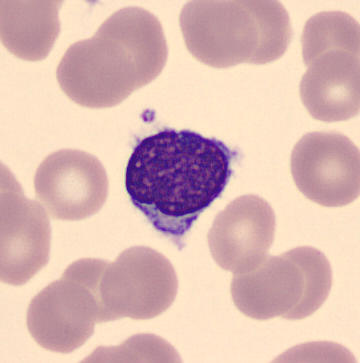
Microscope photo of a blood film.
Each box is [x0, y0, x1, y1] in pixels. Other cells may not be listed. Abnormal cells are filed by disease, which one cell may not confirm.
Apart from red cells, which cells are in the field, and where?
Marginal zone lymphoma cell: [123, 124, 236, 239]